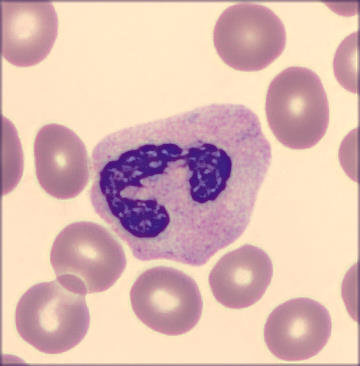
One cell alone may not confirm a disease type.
Blood smear, cell morphology.
Neutrophil.